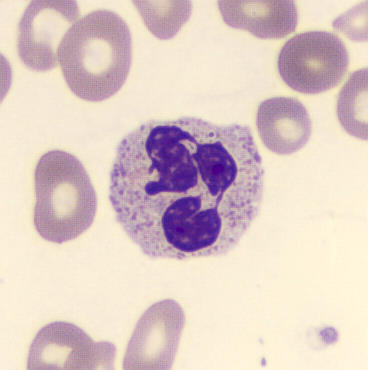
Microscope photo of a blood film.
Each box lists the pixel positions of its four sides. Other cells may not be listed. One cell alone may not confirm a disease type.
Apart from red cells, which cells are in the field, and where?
Neutrophil: left=106, top=115, right=265, bottom=262